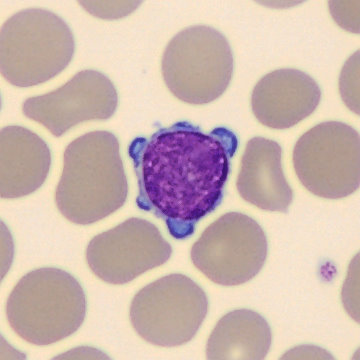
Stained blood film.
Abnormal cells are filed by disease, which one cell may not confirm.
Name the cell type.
The cell is a lymphocyte.